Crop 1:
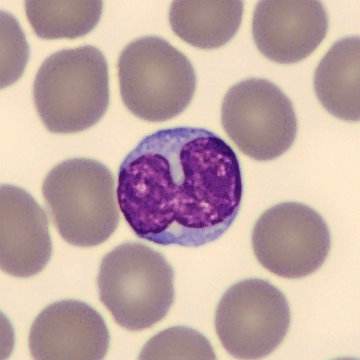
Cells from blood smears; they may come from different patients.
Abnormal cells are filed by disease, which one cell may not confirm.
Follicular lymphoma cell.
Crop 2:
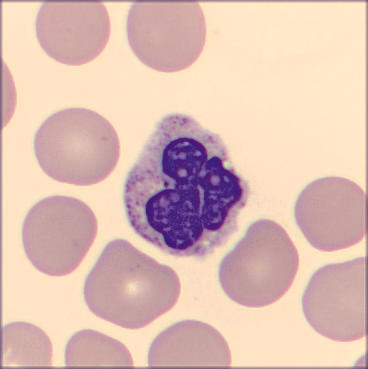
Neutrophil.
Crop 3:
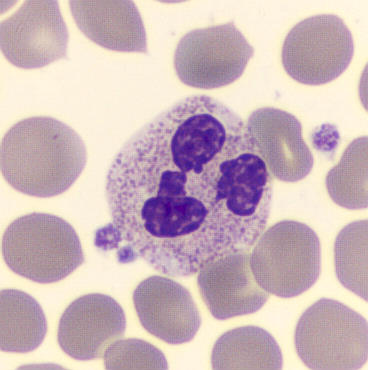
Neutrophil.